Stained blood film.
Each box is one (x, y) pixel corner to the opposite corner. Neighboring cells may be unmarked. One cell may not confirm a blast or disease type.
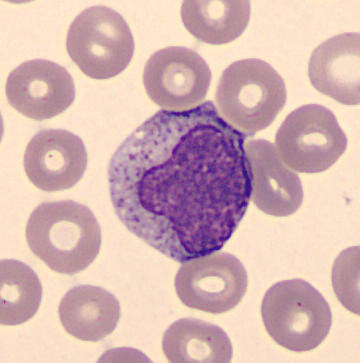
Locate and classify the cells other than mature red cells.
Myelocyte: (105, 101) to (255, 263)